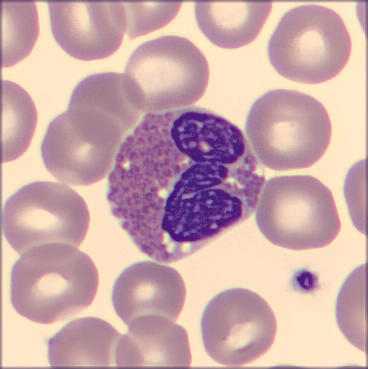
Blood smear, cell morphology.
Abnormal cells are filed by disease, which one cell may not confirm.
The cell is an eosinophil.